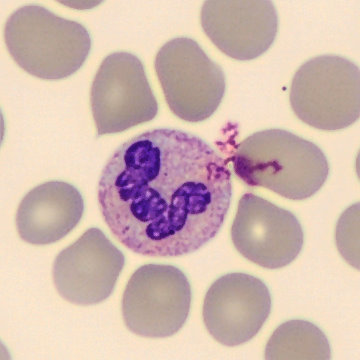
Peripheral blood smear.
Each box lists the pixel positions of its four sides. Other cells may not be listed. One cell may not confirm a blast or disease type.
left=96, top=124, right=235, bottom=260: neutrophil